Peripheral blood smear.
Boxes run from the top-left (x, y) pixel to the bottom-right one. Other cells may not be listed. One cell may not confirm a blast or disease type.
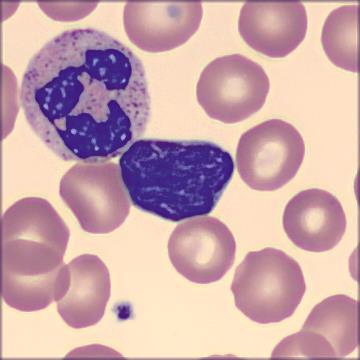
Chronic lymphocytic leukemia cell: (119, 135) to (235, 222)